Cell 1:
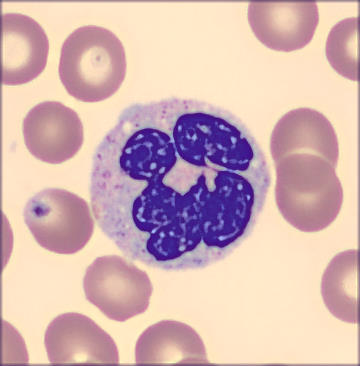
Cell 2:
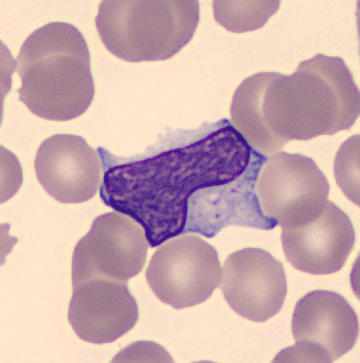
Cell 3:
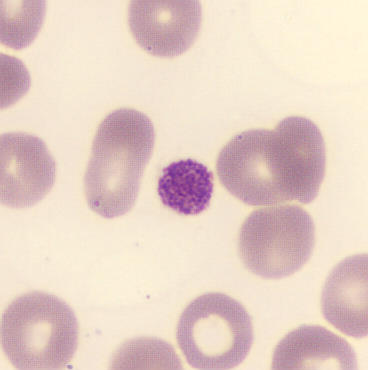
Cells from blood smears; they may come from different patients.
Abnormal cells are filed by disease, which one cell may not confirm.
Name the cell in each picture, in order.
Cell 1: neutrophil
Cell 2: large granular lymphocyte
Cell 3: giant platelet